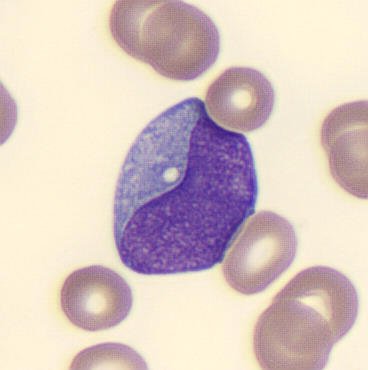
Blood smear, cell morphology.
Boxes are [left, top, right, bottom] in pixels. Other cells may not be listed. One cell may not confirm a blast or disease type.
[108, 97, 263, 278]: myeloblast